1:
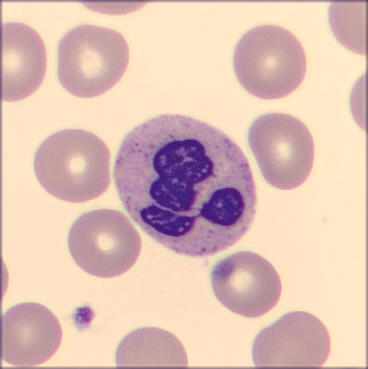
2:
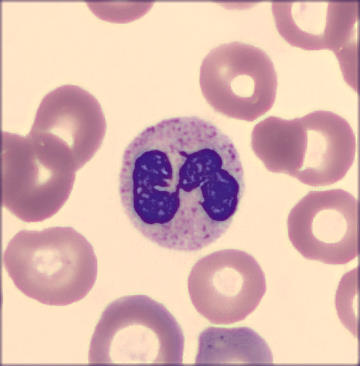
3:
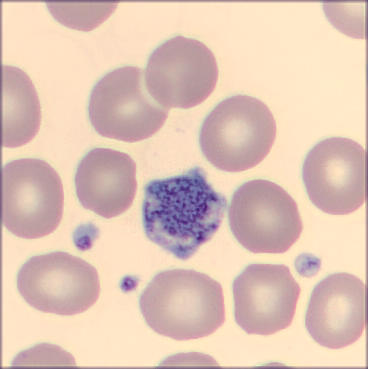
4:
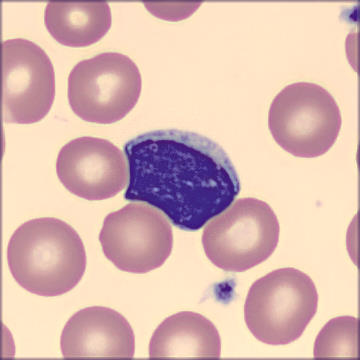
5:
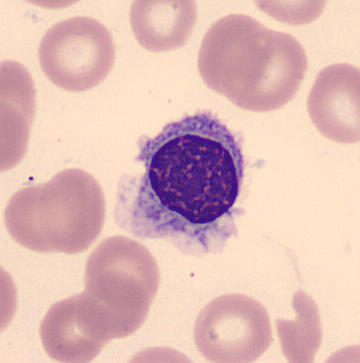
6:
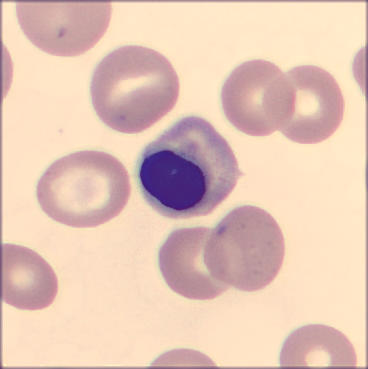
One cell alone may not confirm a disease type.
Cells from blood smears; they may come from different patients.
1: neutrophil
2: neutrophil
3: giant platelet
4: chronic lymphocytic leukemia cell
5: marginal zone lymphoma cell
6: erythroblast